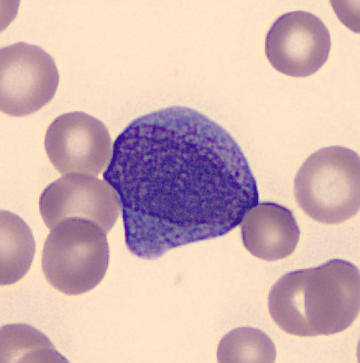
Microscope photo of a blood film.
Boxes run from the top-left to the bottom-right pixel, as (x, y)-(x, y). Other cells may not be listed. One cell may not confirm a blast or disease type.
(101, 105)-(258, 260): acute promyelocytic leukemia (AML-M3) cell